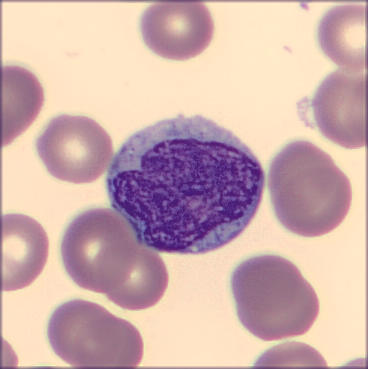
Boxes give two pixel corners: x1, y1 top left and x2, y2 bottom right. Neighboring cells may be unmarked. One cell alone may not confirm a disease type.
Microscope photo of a blood film.
x1=104 y1=113 x2=265 y2=257: monocyte